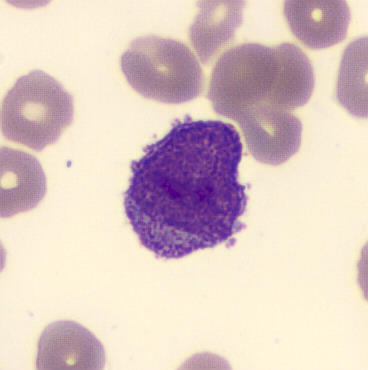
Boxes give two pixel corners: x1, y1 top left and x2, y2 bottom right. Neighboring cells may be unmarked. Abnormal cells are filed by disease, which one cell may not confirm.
Stained blood film.
Acute promyelocytic leukemia (AML-M3) cell: x1=122 y1=117 x2=250 y2=261